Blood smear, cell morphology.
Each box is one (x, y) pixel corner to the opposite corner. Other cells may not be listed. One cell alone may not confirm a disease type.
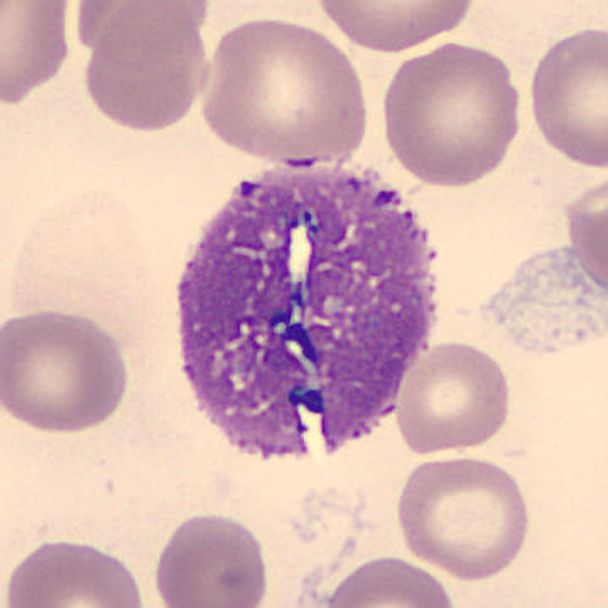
(172, 157) to (441, 459): lysed cell